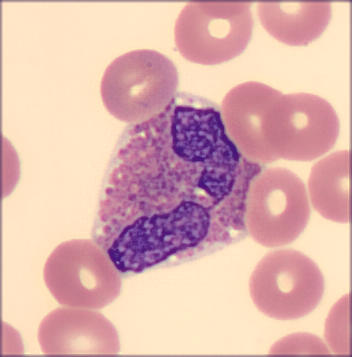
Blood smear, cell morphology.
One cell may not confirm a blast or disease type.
The cell is an eosinophil.